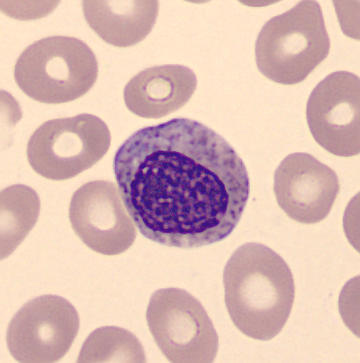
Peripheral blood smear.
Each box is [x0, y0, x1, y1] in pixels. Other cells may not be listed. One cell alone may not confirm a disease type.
[112, 116, 251, 252]: myelocyte